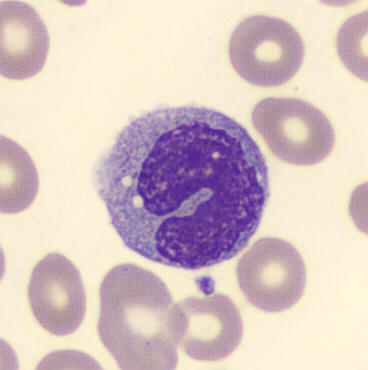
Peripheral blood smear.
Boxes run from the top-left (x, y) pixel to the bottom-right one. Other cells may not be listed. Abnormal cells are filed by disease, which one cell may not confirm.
Monocyte: (94, 101) to (271, 273)